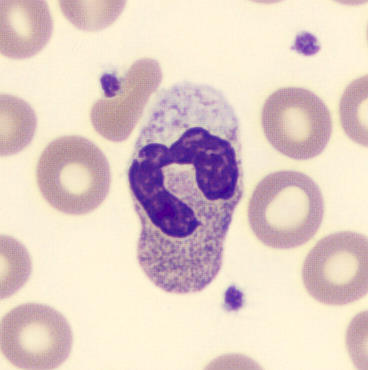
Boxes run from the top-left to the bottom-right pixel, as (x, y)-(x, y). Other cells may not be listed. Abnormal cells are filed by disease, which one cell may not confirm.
Peripheral blood smear.
Neutrophil: (126, 77)-(246, 296)